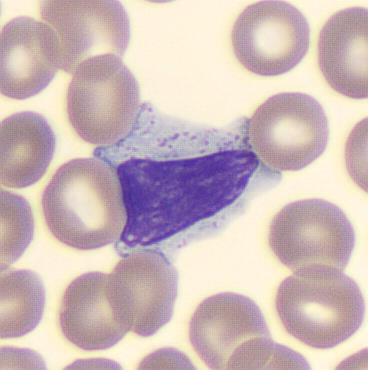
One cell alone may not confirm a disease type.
Blood smear, cell morphology.
Cell type: large granular lymphocyte.